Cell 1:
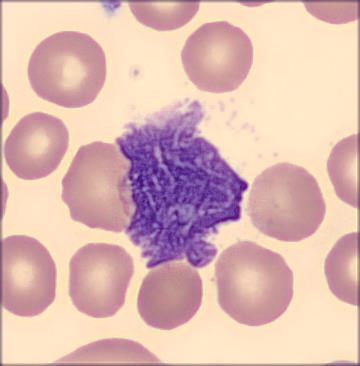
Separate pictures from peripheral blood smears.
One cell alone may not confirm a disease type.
Lysed cell.
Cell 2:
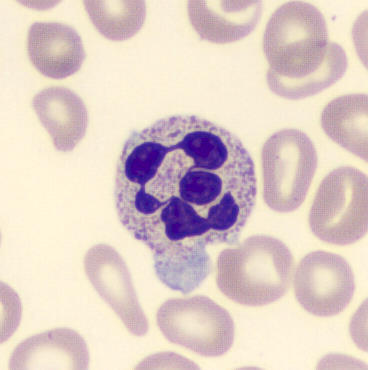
Neutrophil.